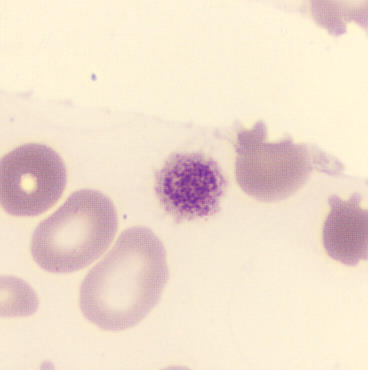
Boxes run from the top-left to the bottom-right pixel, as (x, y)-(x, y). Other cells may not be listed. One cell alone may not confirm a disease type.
Microscope photo of a blood film.
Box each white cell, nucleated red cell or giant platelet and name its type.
Giant platelet: (152, 155)-(228, 221)